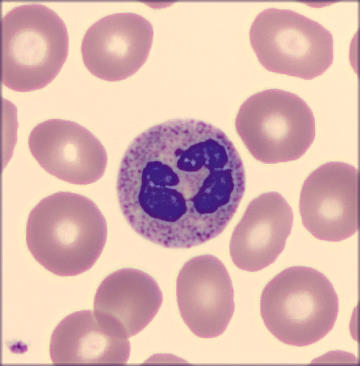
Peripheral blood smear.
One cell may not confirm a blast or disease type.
Neutrophil.